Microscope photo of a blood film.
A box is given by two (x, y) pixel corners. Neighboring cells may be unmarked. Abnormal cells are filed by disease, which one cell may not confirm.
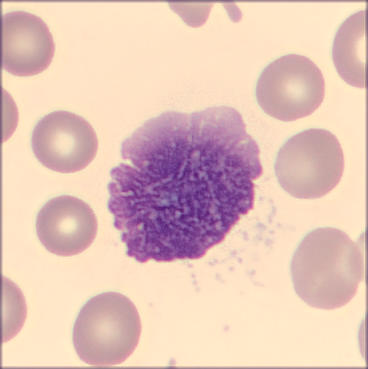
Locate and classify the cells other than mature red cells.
Lysed cell: (105, 109)-(260, 264)